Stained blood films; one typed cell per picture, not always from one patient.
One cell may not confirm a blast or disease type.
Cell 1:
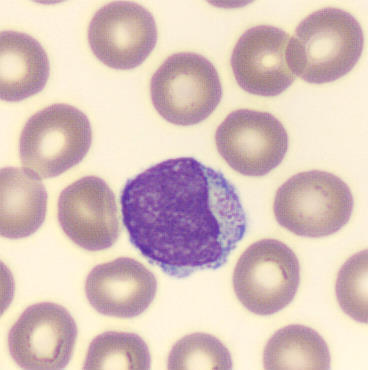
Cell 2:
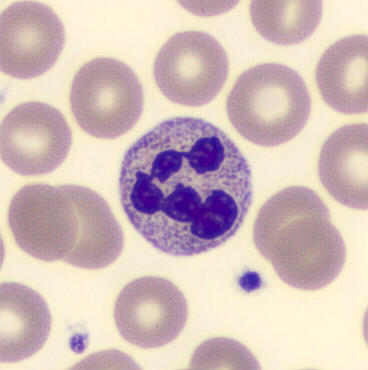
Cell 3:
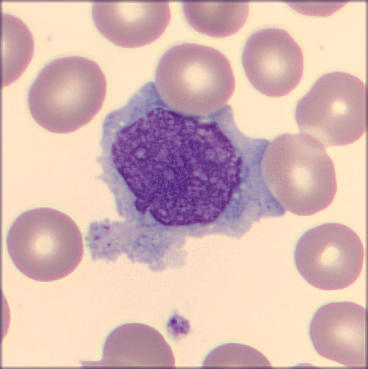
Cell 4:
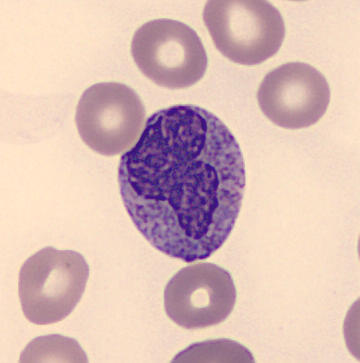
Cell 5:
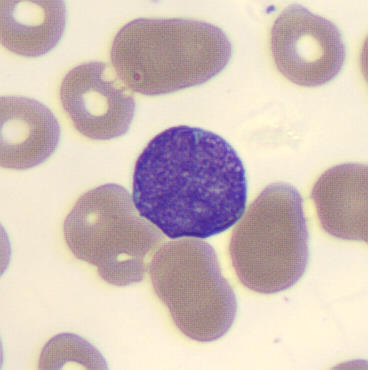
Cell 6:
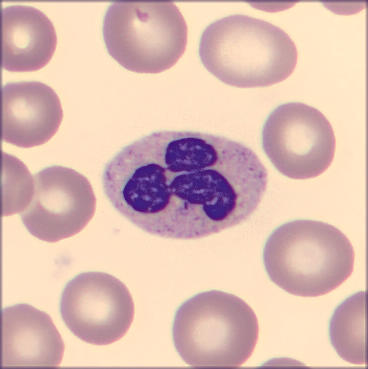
Cell 1: large granular lymphocyte
Cell 2: neutrophil
Cell 3: hyperbasophilic/activated lymphocyte
Cell 4: metamyelocyte
Cell 5: undifferentiated blast
Cell 6: neutrophil